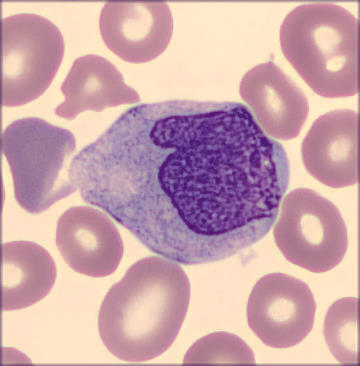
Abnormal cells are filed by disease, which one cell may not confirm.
Stained blood film.
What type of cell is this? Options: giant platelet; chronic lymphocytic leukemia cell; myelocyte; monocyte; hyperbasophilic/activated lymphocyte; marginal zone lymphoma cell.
The cell is a monocyte.